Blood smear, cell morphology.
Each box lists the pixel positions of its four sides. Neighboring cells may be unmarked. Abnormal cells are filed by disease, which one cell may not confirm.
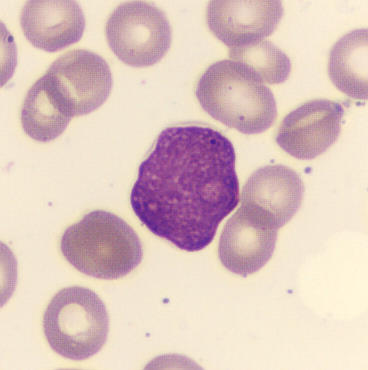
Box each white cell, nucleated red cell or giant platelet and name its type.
Lymphoblast: left=128, top=120, right=241, bottom=251